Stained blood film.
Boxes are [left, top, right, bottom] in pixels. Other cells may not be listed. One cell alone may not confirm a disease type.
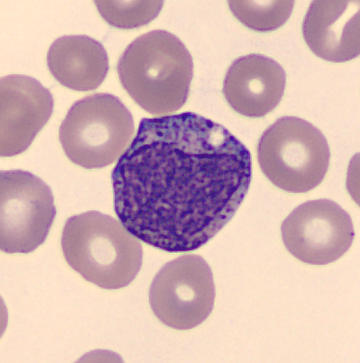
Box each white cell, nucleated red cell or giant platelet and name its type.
Promyelocyte: [110, 107, 252, 254]